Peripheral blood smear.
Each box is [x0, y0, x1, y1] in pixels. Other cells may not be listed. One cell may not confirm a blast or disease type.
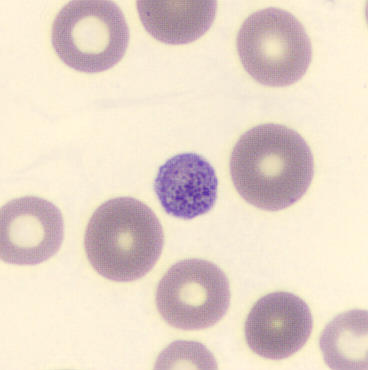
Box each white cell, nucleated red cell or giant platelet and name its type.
Giant platelet: [152, 137, 225, 231]